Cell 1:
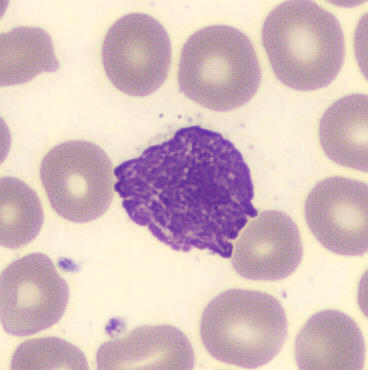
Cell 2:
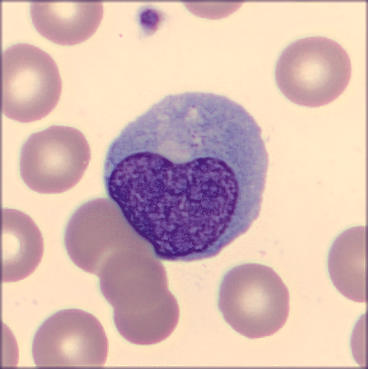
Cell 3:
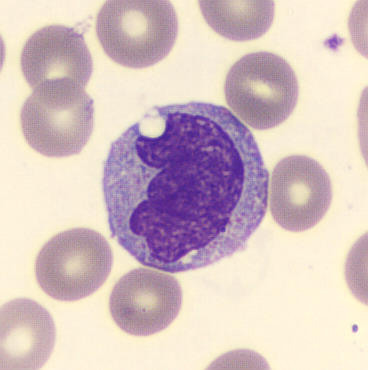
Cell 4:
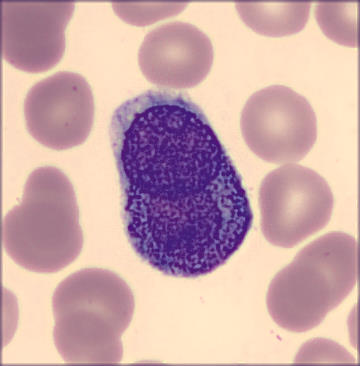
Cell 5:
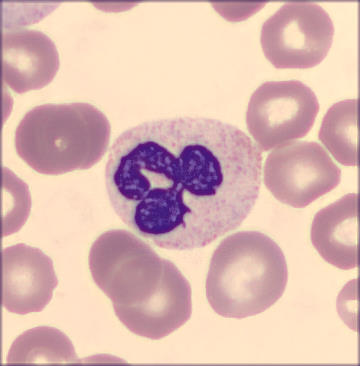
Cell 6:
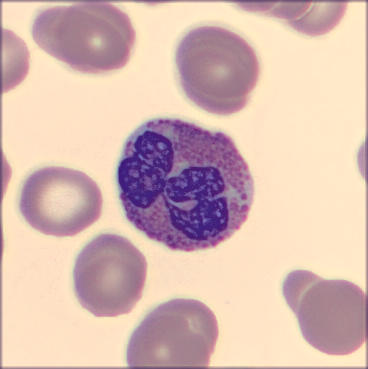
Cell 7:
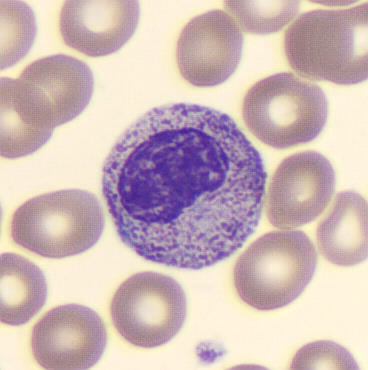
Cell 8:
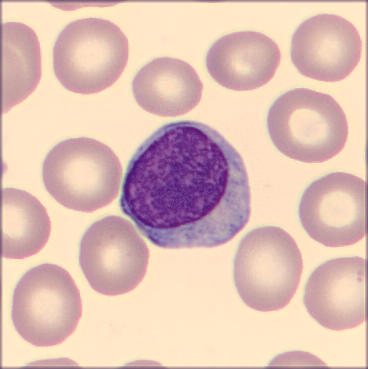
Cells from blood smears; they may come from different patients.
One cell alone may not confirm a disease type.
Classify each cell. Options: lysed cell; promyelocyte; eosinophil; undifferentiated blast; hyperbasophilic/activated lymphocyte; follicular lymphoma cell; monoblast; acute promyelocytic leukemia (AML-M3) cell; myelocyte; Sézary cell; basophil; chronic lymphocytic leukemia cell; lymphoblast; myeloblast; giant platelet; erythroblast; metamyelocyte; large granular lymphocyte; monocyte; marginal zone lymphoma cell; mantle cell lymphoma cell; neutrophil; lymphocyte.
Cell 1: lysed cell
Cell 2: hyperbasophilic/activated lymphocyte
Cell 3: monocyte
Cell 4: acute promyelocytic leukemia (AML-M3) cell
Cell 5: neutrophil
Cell 6: eosinophil
Cell 7: metamyelocyte
Cell 8: lymphocyte